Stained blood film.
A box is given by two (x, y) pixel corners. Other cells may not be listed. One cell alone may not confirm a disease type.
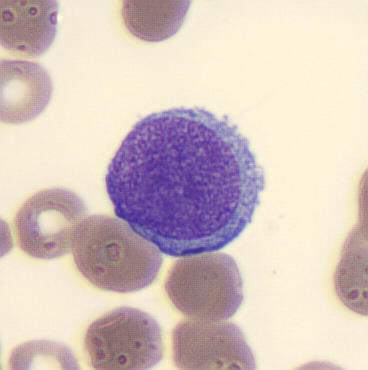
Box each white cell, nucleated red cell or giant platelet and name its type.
Undifferentiated blast: (102, 102)-(268, 258)